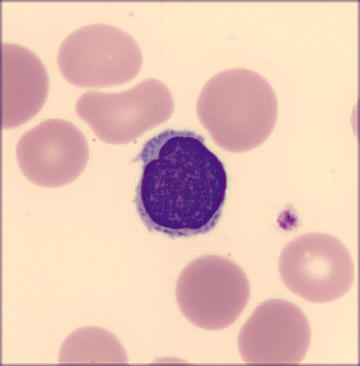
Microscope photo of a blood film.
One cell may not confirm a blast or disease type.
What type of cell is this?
Follicular lymphoma cell.